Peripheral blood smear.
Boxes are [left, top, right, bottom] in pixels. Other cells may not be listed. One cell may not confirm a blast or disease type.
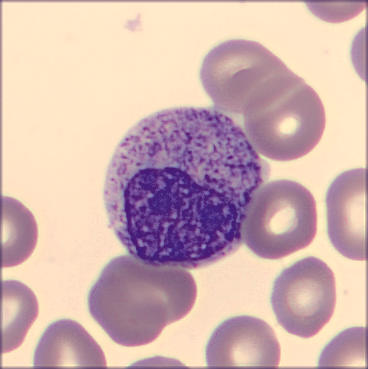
[101, 106, 265, 270]: myelocyte